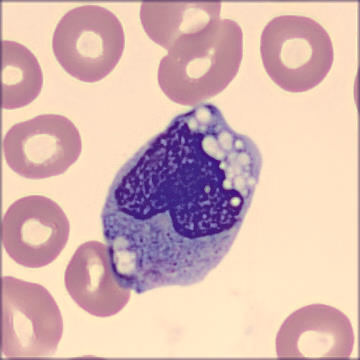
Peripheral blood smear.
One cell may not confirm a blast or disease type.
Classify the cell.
The cell is a monocyte.